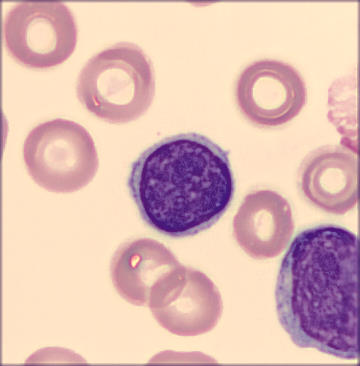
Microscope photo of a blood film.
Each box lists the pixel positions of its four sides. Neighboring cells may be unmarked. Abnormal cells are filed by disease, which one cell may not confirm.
Chronic lymphocytic leukemia cell: left=127, top=132, right=236, bottom=238
Chronic lymphocytic leukemia cell: left=279, top=210, right=350, bottom=352